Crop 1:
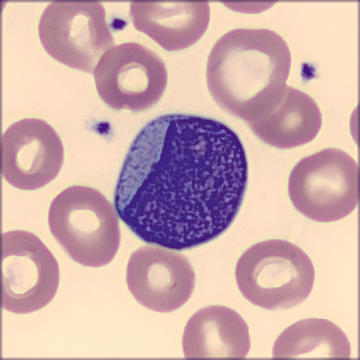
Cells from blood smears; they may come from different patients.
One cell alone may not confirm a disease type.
Undifferentiated blast.
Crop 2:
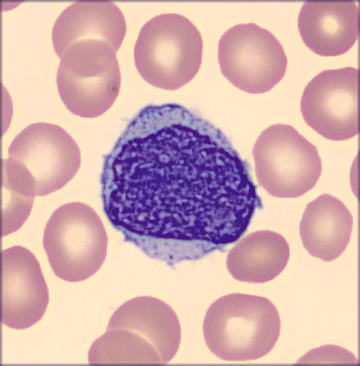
Marginal zone lymphoma cell.